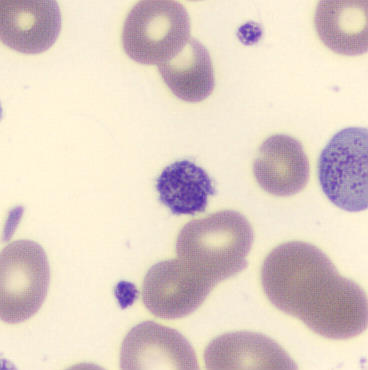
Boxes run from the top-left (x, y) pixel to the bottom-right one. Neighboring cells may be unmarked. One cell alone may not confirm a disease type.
Blood smear, cell morphology.
Giant platelet: (152, 156) to (216, 218)
Giant platelet: (314, 122) to (367, 214)